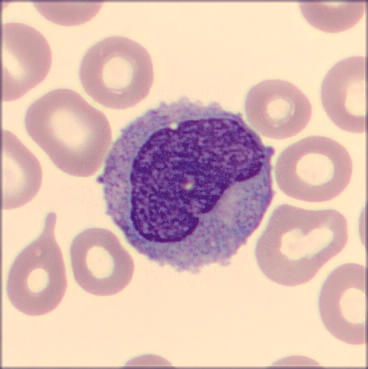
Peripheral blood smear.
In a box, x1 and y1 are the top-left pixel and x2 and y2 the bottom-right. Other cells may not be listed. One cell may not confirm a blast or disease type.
x1=98 y1=97 x2=276 y2=275: monocyte